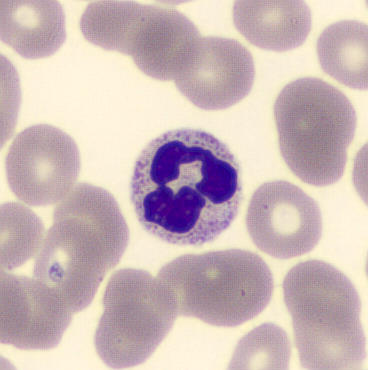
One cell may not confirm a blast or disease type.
Microscope photo of a blood film.
This is a neutrophil.